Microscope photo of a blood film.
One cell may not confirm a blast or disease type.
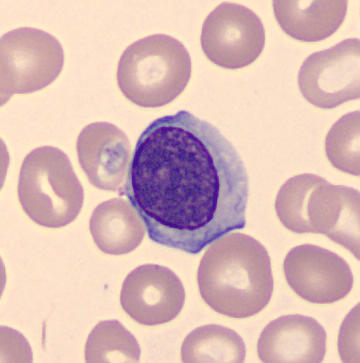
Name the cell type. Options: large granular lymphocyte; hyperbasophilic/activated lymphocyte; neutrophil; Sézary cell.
The cell is a hyperbasophilic/activated lymphocyte.